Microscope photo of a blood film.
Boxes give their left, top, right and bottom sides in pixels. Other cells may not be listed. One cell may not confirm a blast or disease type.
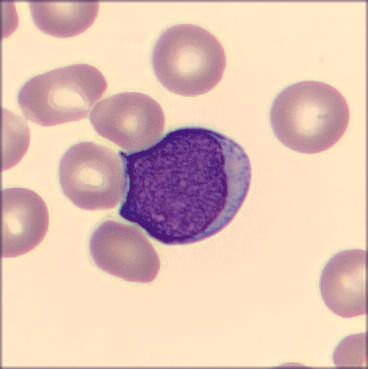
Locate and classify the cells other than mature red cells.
Lymphoblast: left=118, top=124, right=252, bottom=246